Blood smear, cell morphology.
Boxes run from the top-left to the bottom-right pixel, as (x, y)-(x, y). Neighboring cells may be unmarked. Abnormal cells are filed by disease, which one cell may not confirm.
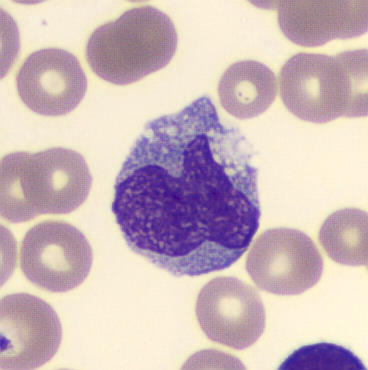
(109, 94)-(265, 279): monocyte